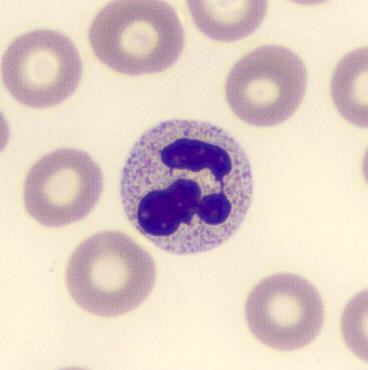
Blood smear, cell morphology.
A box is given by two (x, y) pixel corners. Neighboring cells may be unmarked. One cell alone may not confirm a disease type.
Neutrophil: (117, 116)-(258, 259)